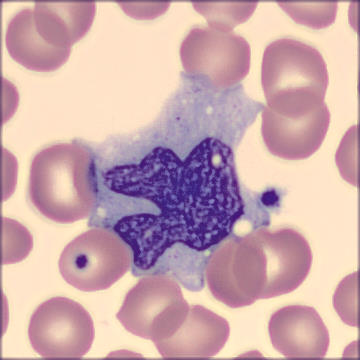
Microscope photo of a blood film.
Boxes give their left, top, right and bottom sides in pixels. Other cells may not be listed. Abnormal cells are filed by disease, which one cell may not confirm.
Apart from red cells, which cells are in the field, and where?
Monocyte: left=89, top=77, right=253, bottom=293